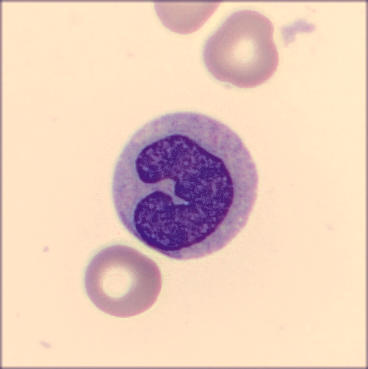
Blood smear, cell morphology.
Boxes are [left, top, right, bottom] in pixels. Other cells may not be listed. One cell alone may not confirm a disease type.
[111, 110, 259, 262]: monocyte